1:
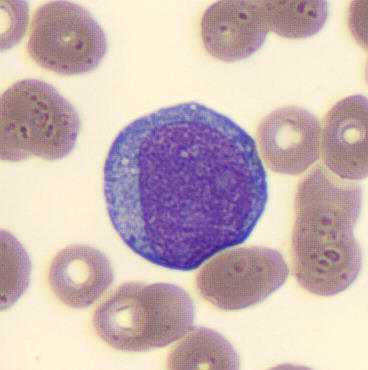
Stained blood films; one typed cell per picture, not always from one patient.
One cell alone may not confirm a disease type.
Undifferentiated blast.
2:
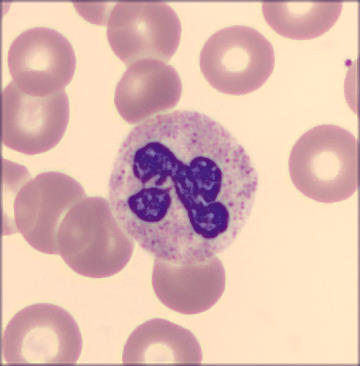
Neutrophil.